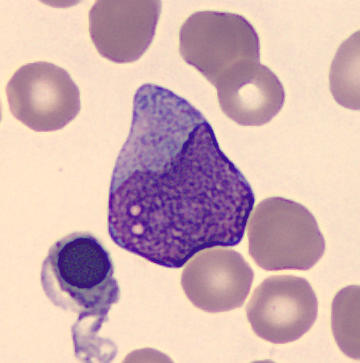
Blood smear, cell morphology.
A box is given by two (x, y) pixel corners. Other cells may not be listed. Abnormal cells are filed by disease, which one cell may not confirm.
Erythroblast: (20, 223)-(117, 308)
Myeloblast: (103, 82)-(253, 269)